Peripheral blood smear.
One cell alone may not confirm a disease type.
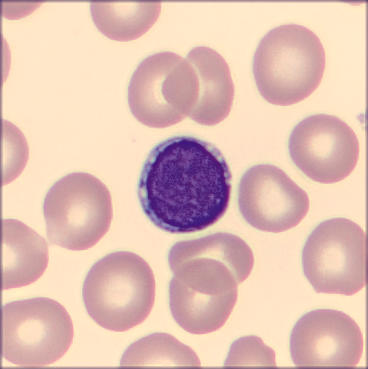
The cell is a lymphocyte.